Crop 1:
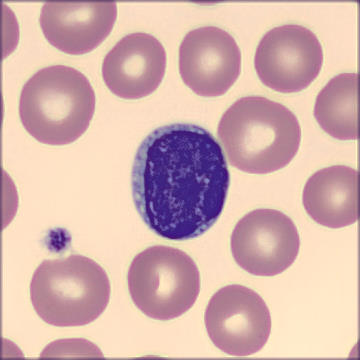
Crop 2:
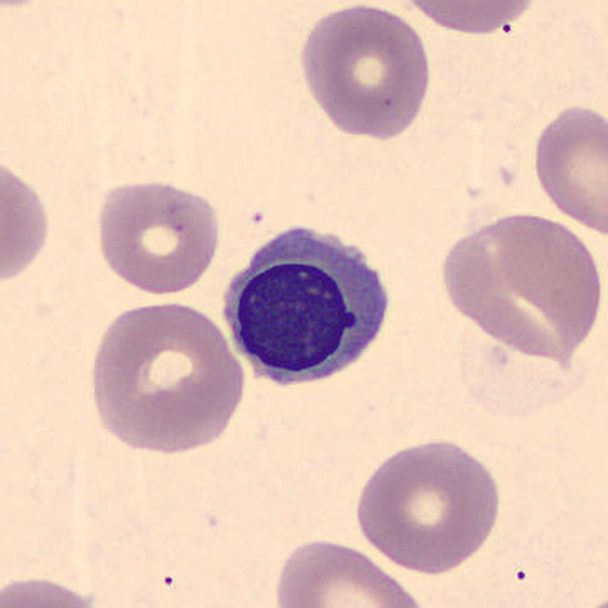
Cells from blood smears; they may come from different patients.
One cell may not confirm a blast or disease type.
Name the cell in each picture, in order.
Crop 1: chronic lymphocytic leukemia cell
Crop 2: erythroblast